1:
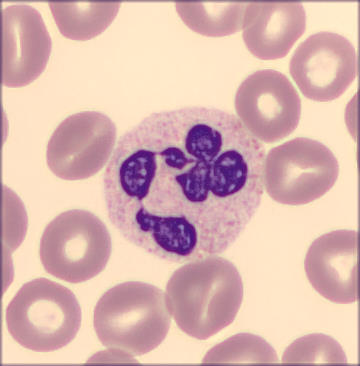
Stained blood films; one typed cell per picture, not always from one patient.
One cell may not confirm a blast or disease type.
Neutrophil.
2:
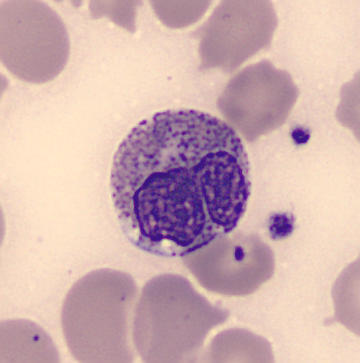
Metamyelocyte.
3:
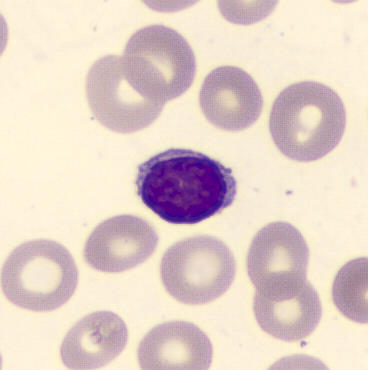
Lymphocyte.
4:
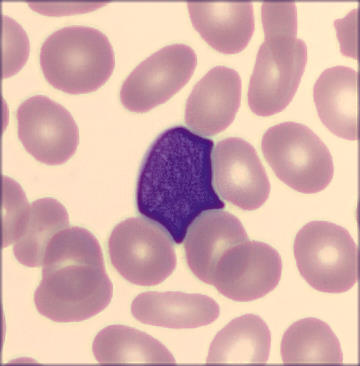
Lymphoblast.
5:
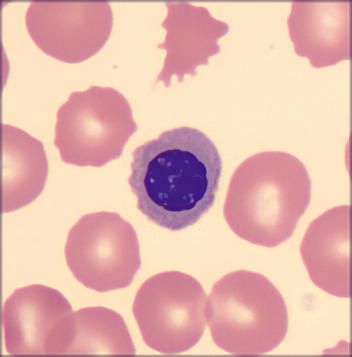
Erythroblast.
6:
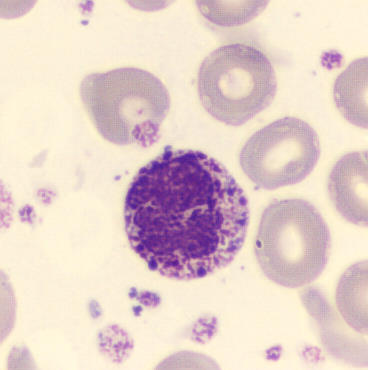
Basophil.
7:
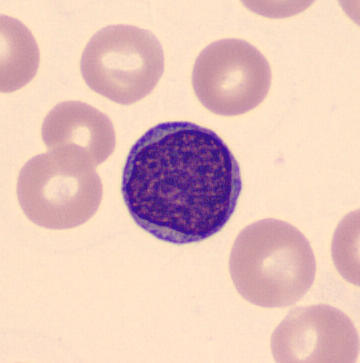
Marginal zone lymphoma cell.
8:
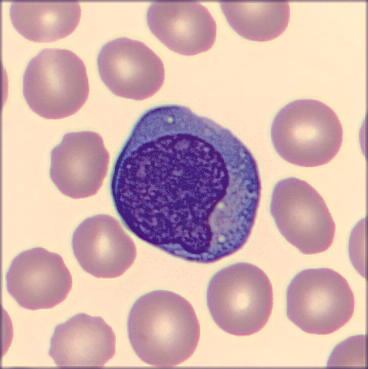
Hyperbasophilic/activated lymphocyte.